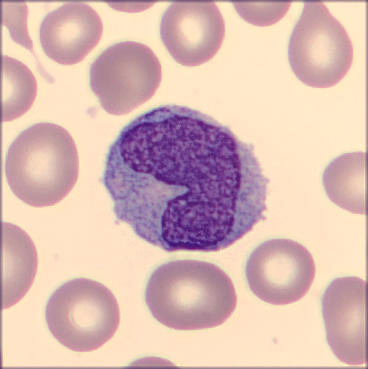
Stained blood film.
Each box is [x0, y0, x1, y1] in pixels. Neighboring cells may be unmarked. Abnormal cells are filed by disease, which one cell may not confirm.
[100, 102, 267, 255]: monocyte